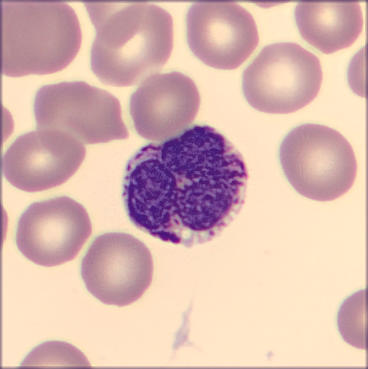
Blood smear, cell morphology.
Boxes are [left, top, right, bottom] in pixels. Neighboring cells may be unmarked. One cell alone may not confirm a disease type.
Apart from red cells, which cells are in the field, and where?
Basophil: [120, 124, 249, 247]